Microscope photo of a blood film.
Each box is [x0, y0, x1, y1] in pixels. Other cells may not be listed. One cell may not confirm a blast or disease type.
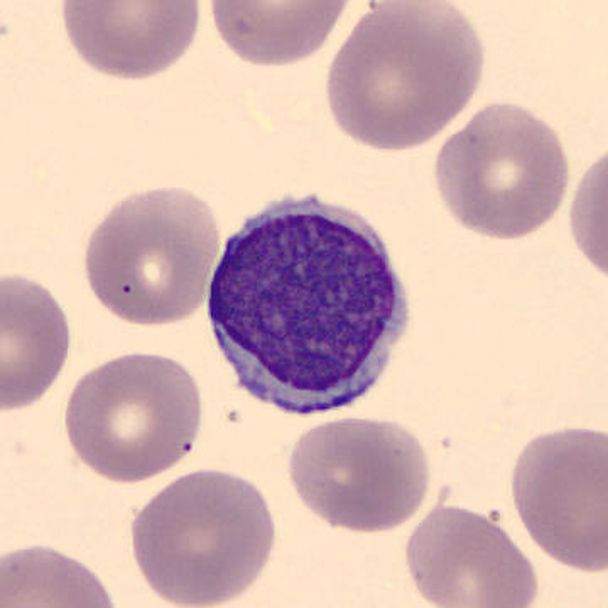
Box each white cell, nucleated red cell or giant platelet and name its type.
Marginal zone lymphoma cell: [206, 193, 410, 416]